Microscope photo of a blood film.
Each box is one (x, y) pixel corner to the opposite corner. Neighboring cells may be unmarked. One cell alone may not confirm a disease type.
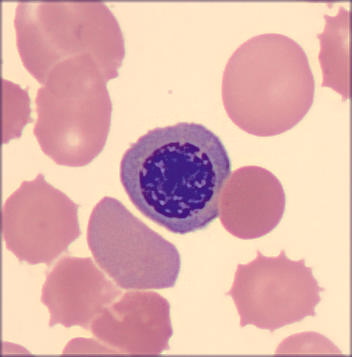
Erythroblast: (121, 119) to (231, 234)